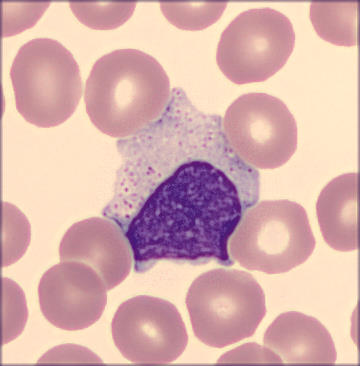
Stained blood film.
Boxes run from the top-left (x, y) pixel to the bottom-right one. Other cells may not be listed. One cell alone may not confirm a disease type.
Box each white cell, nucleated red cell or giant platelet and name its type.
Large granular lymphocyte: (103, 86) to (257, 270)